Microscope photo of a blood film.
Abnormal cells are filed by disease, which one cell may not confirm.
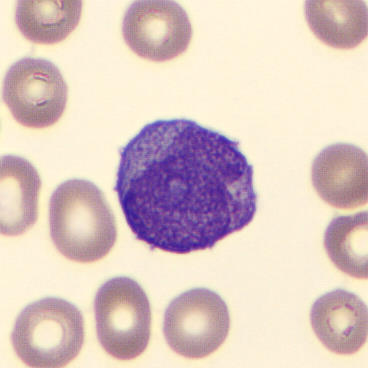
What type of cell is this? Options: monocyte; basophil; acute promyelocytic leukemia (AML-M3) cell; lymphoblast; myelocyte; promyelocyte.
This is an acute promyelocytic leukemia (AML-M3) cell.